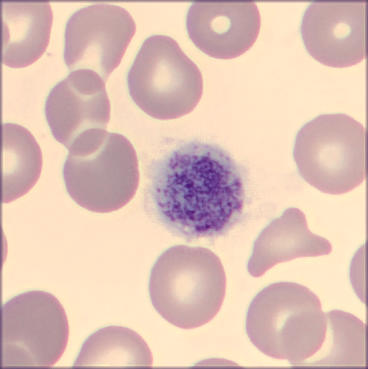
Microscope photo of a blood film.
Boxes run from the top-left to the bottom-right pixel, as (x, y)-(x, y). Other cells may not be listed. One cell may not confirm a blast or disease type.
(145, 138)-(246, 241): giant platelet